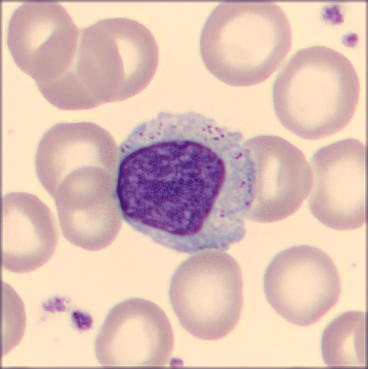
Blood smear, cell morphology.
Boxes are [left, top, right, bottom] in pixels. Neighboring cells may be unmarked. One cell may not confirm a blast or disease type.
[111, 107, 254, 256]: large granular lymphocyte